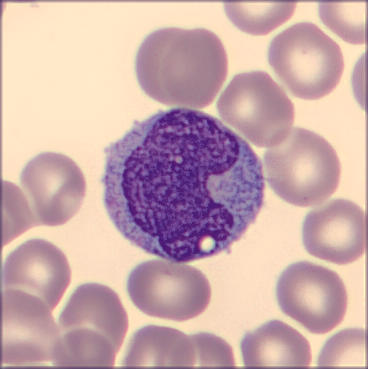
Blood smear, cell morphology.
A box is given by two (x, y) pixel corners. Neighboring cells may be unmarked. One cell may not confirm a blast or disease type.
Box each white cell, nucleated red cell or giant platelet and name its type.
Monocyte: (101, 104)-(264, 262)